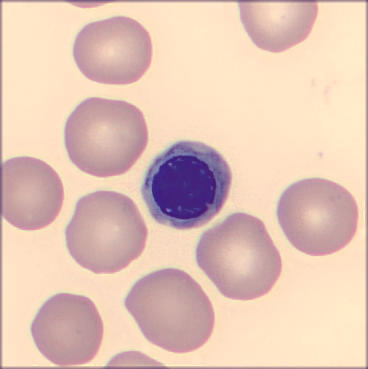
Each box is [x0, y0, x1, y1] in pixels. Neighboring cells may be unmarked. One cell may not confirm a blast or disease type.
Peripheral blood smear.
Erythroblast: [140, 137, 234, 230]